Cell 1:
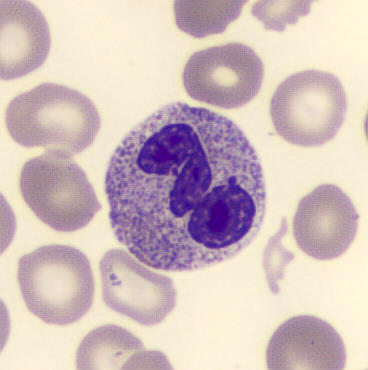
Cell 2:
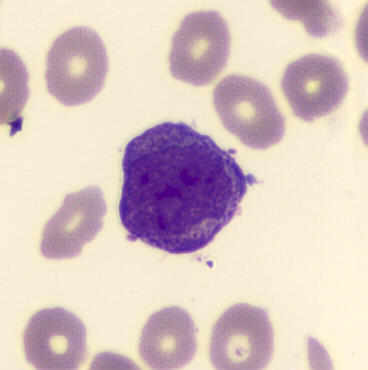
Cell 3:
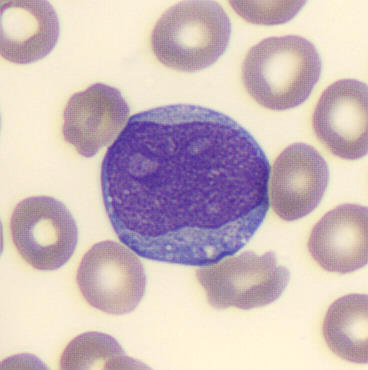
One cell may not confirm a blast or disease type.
Cells from blood smears; they may come from different patients.
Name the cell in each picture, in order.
Cell 1: neutrophil
Cell 2: acute promyelocytic leukemia (AML-M3) cell
Cell 3: myeloblast